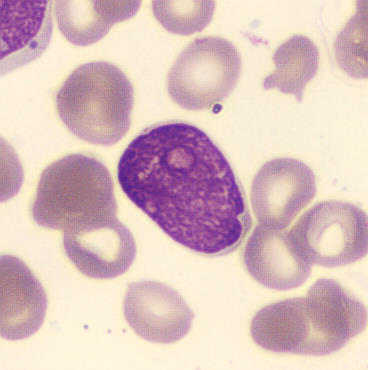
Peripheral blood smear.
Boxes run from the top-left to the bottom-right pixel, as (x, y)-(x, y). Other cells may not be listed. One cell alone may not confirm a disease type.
Lymphoblast: (114, 119)-(251, 258)